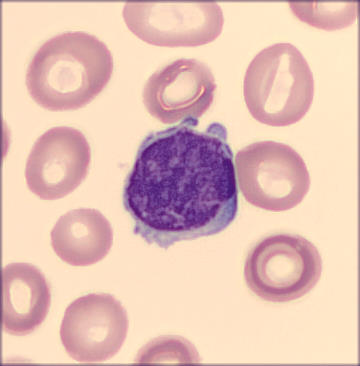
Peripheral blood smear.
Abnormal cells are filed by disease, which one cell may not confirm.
This is a chronic lymphocytic leukemia cell.